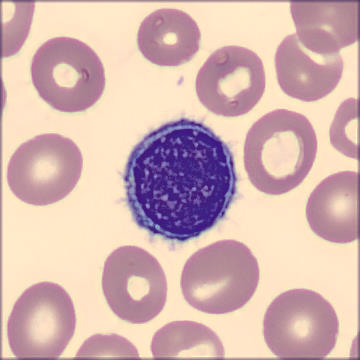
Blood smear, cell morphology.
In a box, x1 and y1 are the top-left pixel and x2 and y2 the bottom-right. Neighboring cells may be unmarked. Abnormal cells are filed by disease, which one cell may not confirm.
x1=122 y1=116 x2=239 y2=242: mantle cell lymphoma cell